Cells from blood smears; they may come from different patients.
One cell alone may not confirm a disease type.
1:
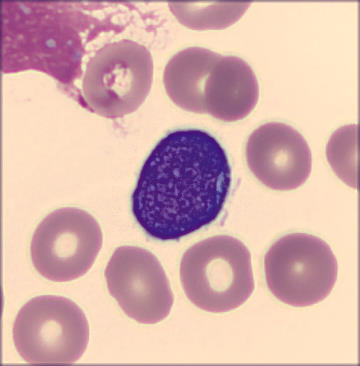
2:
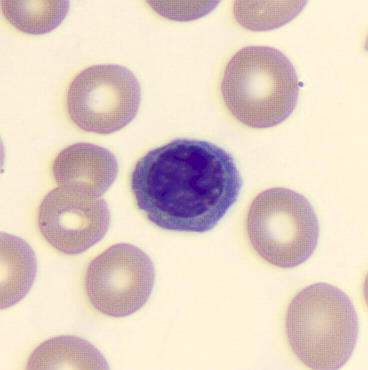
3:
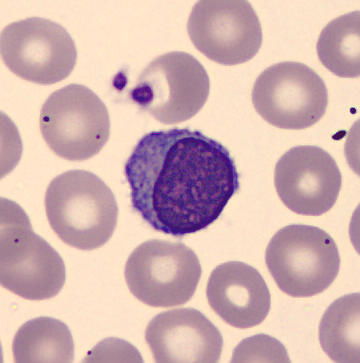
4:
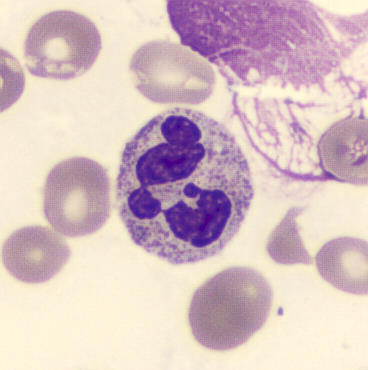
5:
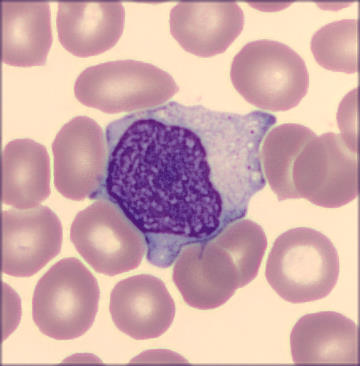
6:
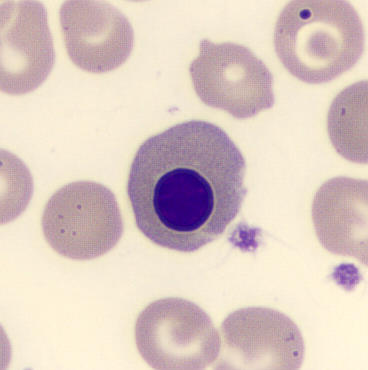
1: lymphoblast
2: erythroblast
3: large granular lymphocyte
4: neutrophil
5: hyperbasophilic/activated lymphocyte
6: erythroblast